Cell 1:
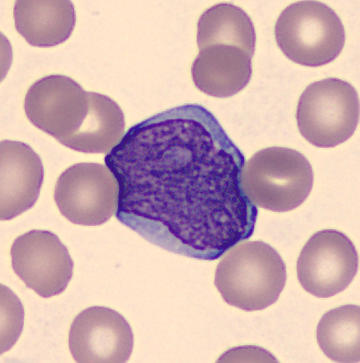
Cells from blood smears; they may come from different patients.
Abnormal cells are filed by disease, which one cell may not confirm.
Lymphoblast.
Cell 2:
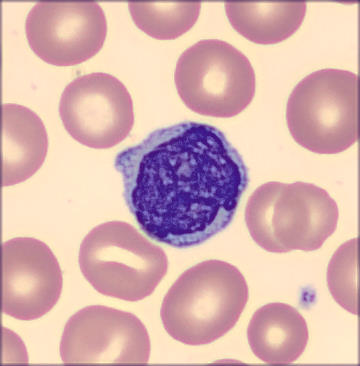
Follicular lymphoma cell.
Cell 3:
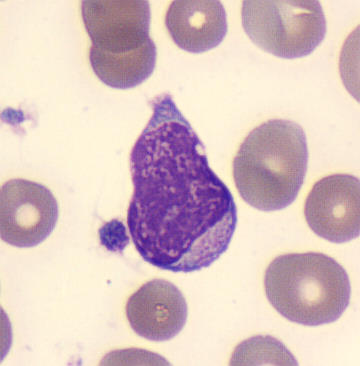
Myelocyte.
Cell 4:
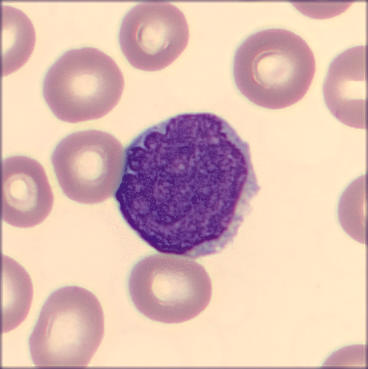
Lymphoblast.
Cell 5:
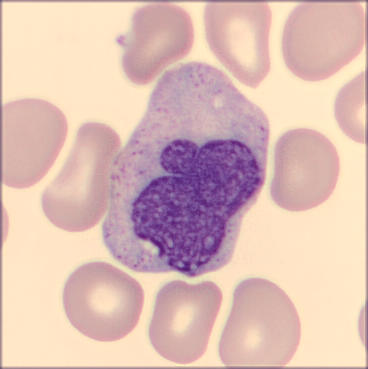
Monocyte.
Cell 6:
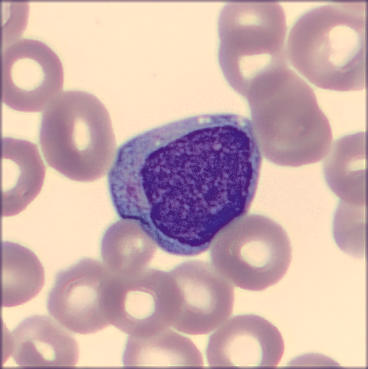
Undifferentiated blast.